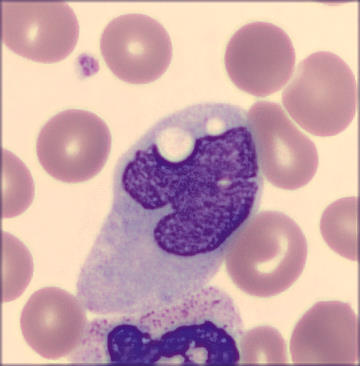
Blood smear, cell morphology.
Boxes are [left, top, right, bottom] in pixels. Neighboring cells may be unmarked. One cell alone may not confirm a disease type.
Monocyte: [84, 75, 264, 313]